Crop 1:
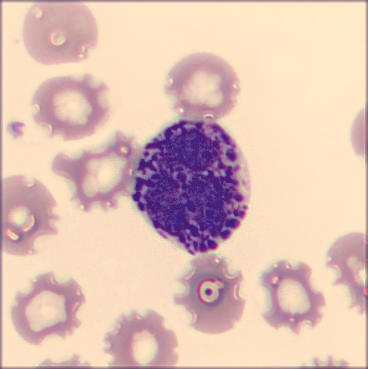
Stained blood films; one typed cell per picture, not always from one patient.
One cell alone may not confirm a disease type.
Basophil.
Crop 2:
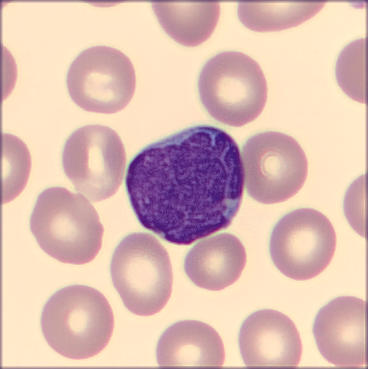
Lymphoblast.